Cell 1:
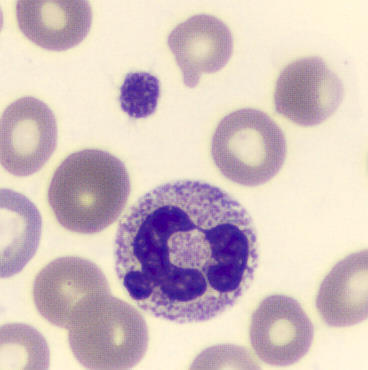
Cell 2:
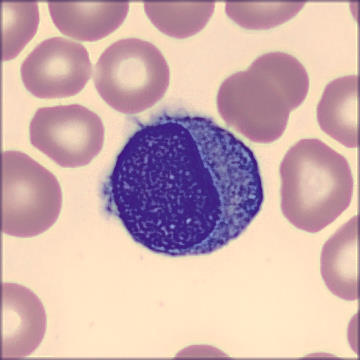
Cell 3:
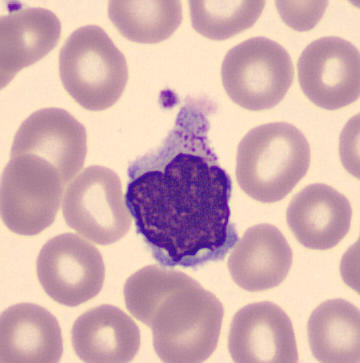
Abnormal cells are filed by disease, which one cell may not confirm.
Separate pictures from peripheral blood smears.
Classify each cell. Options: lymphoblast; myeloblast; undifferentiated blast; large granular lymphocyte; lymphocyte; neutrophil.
Cell 1: neutrophil
Cell 2: myeloblast
Cell 3: large granular lymphocyte